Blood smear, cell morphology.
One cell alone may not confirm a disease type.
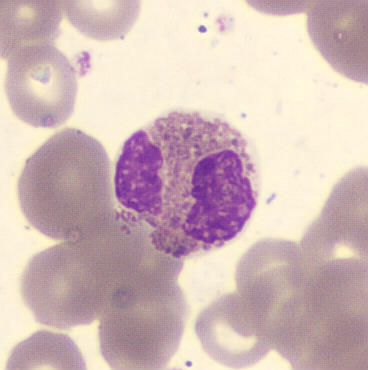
Eosinophil.